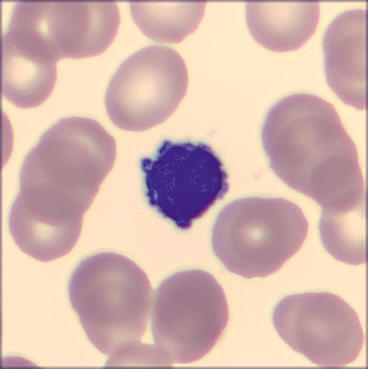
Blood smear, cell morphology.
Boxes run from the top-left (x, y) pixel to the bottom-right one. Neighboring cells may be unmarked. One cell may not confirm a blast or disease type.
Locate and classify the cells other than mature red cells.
Lymphocyte: (138, 136) to (228, 228)